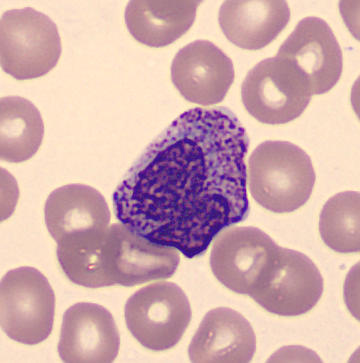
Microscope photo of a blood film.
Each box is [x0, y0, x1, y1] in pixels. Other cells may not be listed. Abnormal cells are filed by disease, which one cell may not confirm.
Metamyelocyte: [112, 102, 252, 257]